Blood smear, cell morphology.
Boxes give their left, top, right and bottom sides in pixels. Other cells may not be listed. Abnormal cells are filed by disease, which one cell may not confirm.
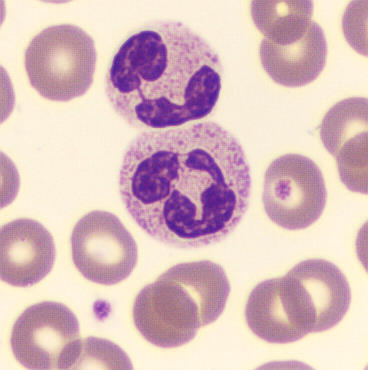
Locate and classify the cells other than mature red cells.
Neutrophil: left=95, top=0, right=228, bottom=116
Neutrophil: left=105, top=103, right=268, bottom=270